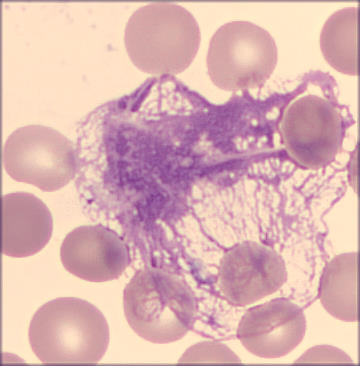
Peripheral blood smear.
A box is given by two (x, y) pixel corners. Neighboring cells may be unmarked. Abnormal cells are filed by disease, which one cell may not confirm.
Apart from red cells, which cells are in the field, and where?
Lysed cell: (77, 73)-(339, 328)